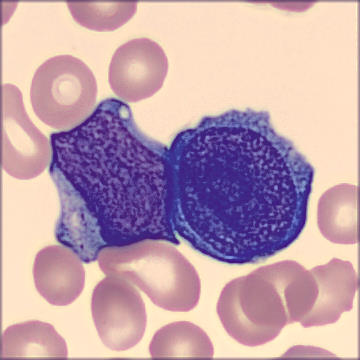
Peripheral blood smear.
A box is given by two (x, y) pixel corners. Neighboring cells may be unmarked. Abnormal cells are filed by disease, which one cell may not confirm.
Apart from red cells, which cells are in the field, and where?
Lymphoblast: (47, 98)-(178, 267)
Lymphoblast: (162, 105)-(316, 265)